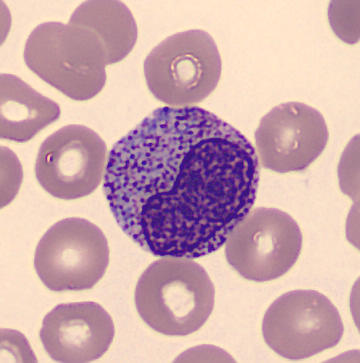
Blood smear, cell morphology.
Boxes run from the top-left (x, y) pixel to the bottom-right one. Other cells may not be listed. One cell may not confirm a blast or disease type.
Myelocyte: (101, 104) to (261, 259)